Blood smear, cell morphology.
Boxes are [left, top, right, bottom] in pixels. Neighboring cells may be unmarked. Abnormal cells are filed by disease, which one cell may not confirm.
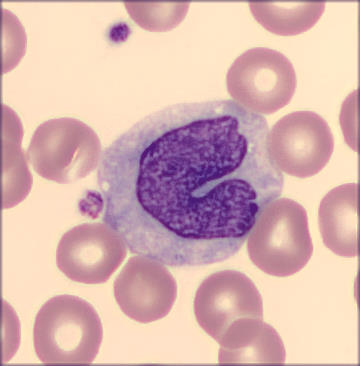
Monocyte: [99, 97, 281, 269]